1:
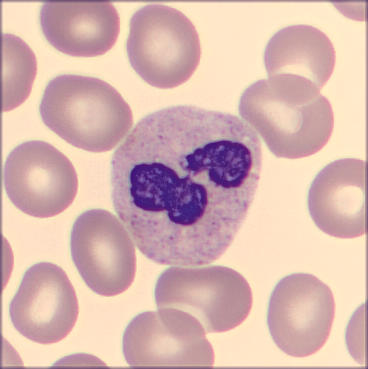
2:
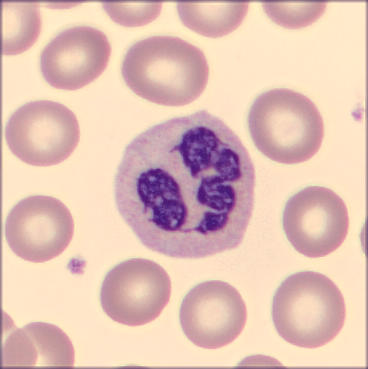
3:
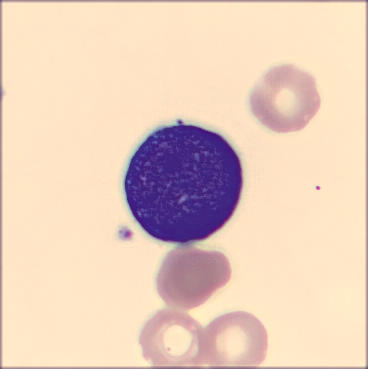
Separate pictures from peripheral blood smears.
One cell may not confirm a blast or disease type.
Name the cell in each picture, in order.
1: neutrophil
2: neutrophil
3: lymphoblast